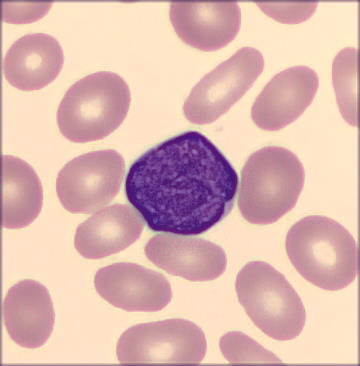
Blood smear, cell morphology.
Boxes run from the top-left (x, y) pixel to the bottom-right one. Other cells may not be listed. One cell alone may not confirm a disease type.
Lymphoblast: (124, 129) to (238, 236)